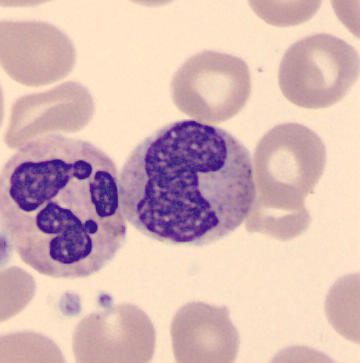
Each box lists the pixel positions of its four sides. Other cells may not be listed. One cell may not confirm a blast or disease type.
Stained blood film.
Metamyelocyte: left=118, top=117, right=256, bottom=247